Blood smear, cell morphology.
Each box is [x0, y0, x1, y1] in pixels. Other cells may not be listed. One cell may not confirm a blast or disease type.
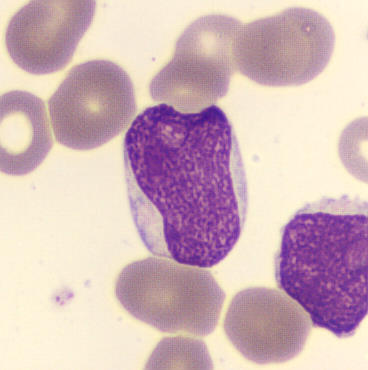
Myeloblast: [121, 101, 252, 269]
Myeloblast: [274, 185, 368, 335]